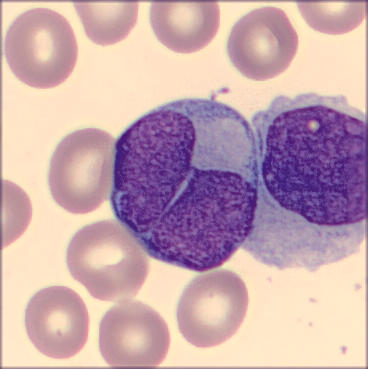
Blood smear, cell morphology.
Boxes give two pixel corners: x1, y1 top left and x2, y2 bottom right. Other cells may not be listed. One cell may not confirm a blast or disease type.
Monoblast: x1=108 y1=98 x2=261 y2=272
Monoblast: x1=240 y1=89 x2=366 y2=273